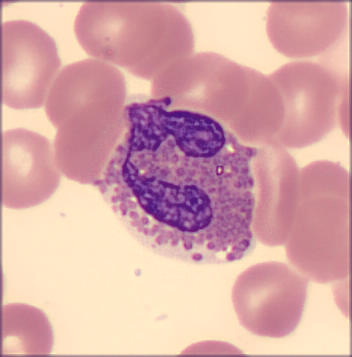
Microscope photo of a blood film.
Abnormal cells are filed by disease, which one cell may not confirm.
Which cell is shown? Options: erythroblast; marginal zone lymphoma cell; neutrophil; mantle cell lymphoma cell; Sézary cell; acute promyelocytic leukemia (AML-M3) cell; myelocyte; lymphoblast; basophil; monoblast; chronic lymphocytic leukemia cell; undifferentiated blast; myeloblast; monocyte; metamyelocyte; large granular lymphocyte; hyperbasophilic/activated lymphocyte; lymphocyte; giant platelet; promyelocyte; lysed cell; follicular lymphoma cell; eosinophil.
Eosinophil.